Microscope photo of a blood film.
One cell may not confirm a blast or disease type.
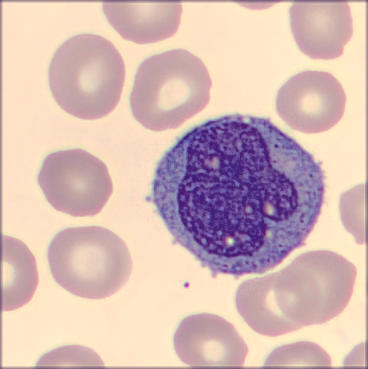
This is a monocyte.